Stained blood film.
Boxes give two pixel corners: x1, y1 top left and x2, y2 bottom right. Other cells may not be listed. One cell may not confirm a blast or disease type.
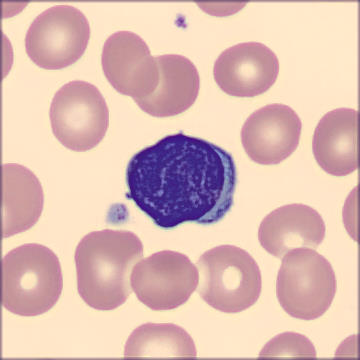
x1=124 y1=130 x2=238 y2=230: Sézary cell